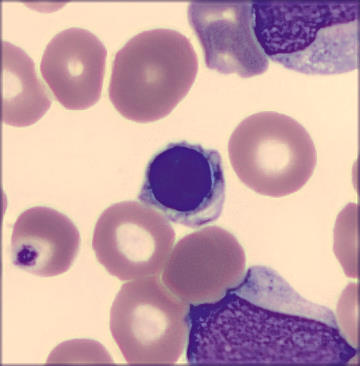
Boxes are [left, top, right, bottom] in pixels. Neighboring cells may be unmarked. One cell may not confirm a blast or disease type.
Microscope photo of a blood film.
[136, 139, 229, 227]: erythroblast